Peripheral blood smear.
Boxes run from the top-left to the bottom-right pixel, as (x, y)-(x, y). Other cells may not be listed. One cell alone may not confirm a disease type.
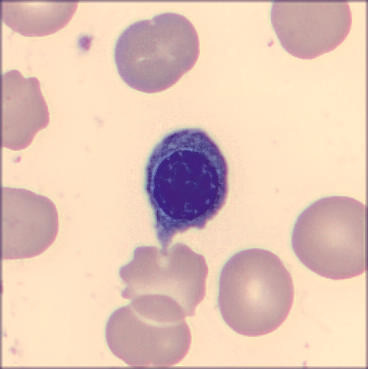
Erythroblast: (141, 125)-(230, 242)